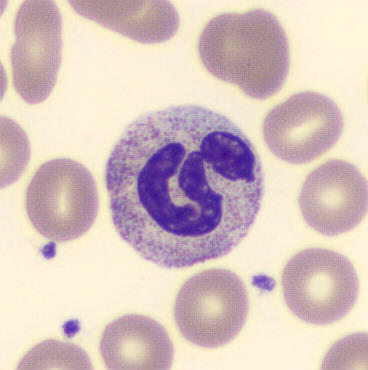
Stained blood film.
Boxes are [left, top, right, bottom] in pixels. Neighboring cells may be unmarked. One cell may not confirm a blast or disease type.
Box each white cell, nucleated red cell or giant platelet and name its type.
Neutrophil: [102, 102, 266, 271]